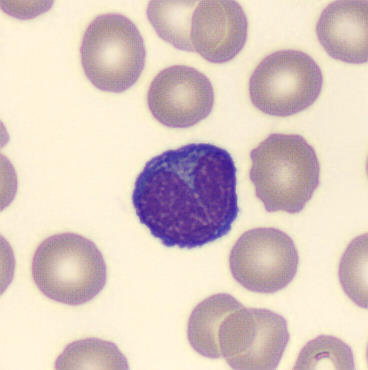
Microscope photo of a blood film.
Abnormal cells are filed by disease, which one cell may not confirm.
The cell is a hyperbasophilic/activated lymphocyte.